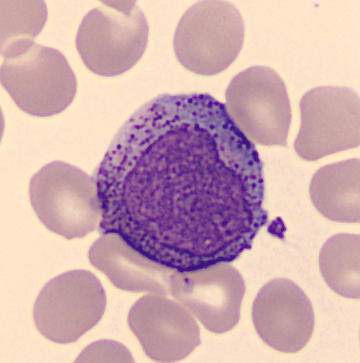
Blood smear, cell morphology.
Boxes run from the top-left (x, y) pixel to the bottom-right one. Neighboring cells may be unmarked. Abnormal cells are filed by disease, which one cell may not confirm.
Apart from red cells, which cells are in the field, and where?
Promyelocyte: (91, 91) to (263, 275)